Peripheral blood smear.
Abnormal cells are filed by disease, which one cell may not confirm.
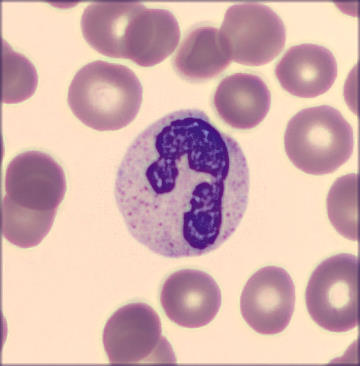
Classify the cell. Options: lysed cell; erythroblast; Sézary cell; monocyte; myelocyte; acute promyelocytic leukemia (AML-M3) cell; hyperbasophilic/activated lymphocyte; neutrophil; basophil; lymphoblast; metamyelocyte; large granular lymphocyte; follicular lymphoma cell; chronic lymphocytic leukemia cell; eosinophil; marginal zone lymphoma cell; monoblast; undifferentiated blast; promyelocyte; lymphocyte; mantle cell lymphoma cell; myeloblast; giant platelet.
The cell is a neutrophil.